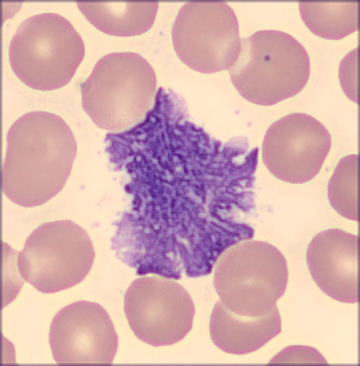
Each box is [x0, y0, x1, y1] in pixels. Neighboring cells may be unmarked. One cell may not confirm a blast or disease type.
Microscope photo of a blood film.
Lysed cell: [104, 88, 257, 282]